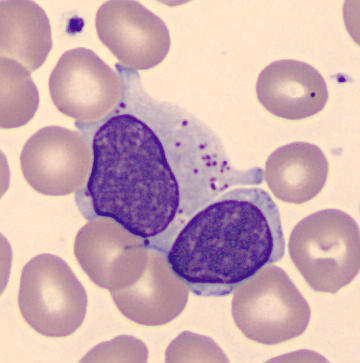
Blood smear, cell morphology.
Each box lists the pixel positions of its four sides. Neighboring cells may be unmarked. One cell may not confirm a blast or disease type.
left=167, top=188, right=281, bottom=295: chronic lymphocytic leukemia cell